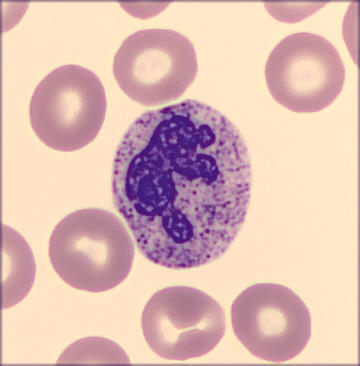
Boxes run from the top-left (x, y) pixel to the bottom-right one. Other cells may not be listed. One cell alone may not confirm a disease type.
Peripheral blood smear.
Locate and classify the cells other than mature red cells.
Neutrophil: (110, 100) to (253, 270)